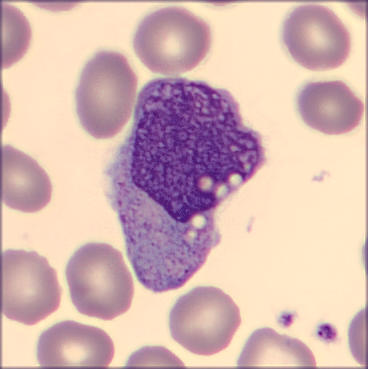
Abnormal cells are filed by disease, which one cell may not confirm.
Blood smear, cell morphology.
The cell is a monocyte.